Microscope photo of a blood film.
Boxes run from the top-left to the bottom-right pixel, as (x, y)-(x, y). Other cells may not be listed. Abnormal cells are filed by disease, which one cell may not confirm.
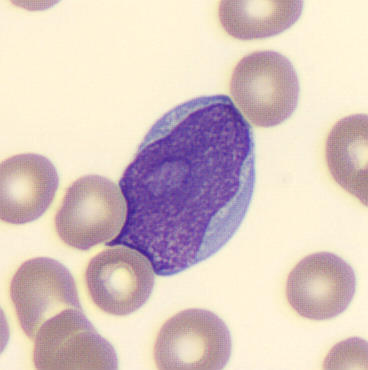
Undifferentiated blast: (115, 90)-(259, 278)